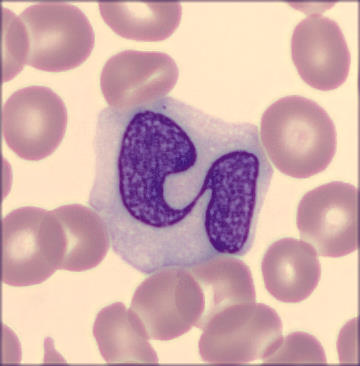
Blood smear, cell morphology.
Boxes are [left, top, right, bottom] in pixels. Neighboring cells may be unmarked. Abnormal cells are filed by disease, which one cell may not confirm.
Monocyte: [88, 95, 259, 275]